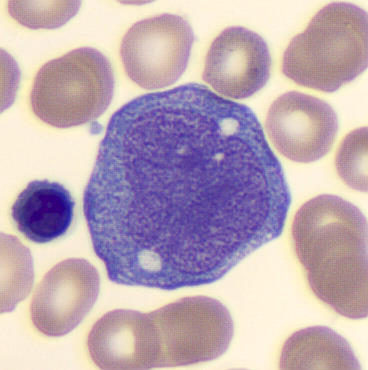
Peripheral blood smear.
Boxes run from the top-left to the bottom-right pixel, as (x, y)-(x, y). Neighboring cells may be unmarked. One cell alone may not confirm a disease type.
(82, 82)-(290, 294): monoblast